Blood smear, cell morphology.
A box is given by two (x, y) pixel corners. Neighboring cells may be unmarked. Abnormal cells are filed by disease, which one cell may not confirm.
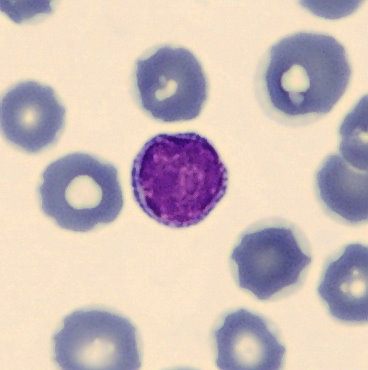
Chronic lymphocytic leukemia cell: (1, 0)-(65, 25)
Chronic lymphocytic leukemia cell: (129, 128)-(230, 229)